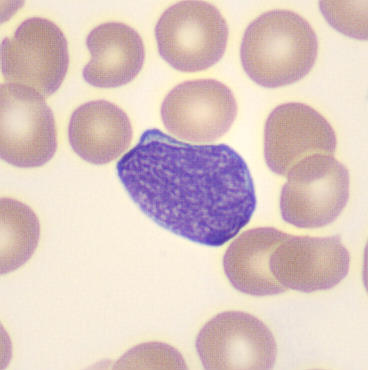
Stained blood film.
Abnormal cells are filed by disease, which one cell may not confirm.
Cell type: undifferentiated blast.